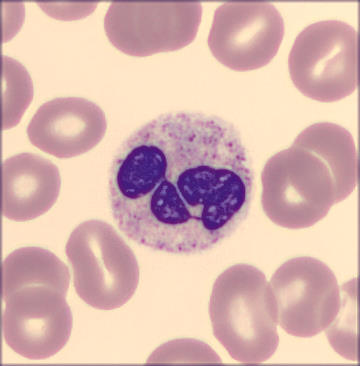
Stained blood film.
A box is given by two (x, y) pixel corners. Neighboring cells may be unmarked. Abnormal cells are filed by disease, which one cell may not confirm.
(107, 106)-(253, 256): neutrophil